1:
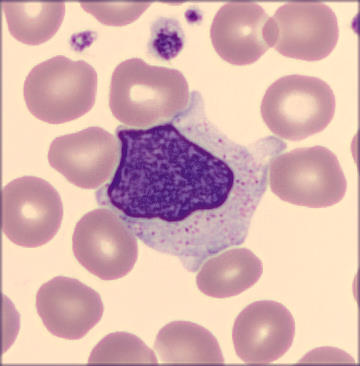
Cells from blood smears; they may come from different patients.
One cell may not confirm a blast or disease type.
Large granular lymphocyte.
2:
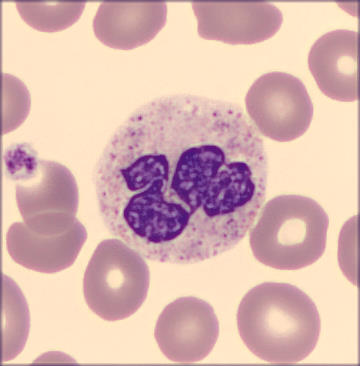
Neutrophil.
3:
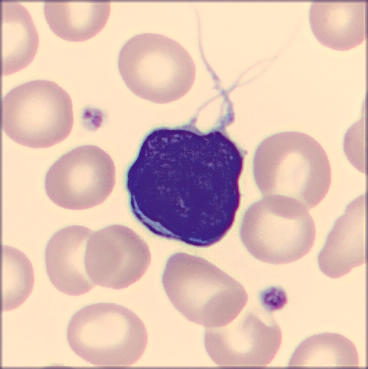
Sézary cell.
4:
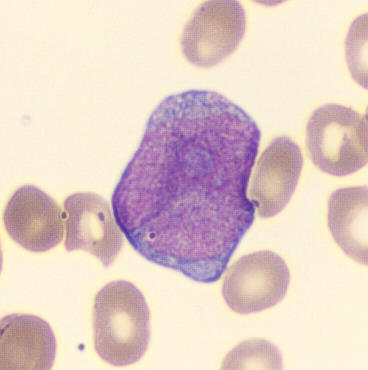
Acute promyelocytic leukemia (AML-M3) cell.
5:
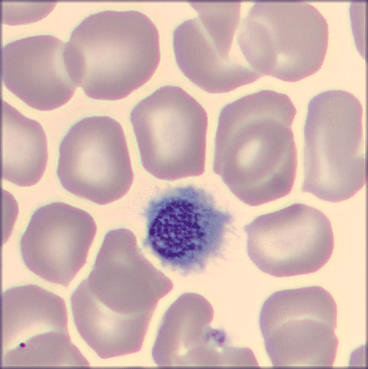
Giant platelet.
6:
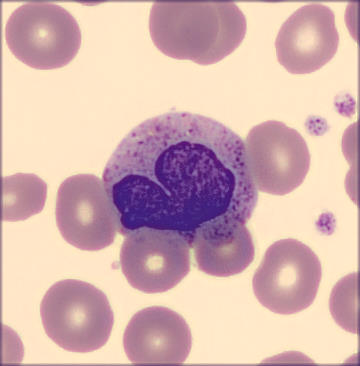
Metamyelocyte.